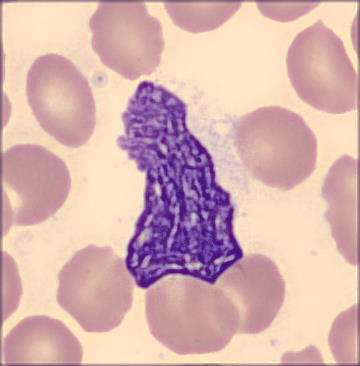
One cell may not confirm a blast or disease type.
Peripheral blood smear.
This is a lysed cell.